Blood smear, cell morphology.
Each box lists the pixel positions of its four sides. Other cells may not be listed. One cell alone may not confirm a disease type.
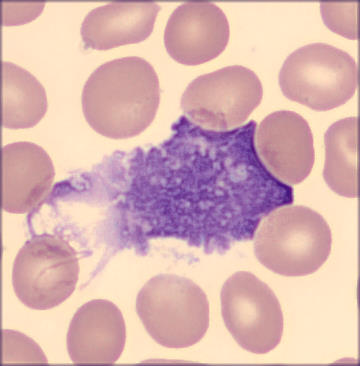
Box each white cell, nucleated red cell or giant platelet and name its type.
Lysed cell: left=30, top=112, right=293, bottom=291